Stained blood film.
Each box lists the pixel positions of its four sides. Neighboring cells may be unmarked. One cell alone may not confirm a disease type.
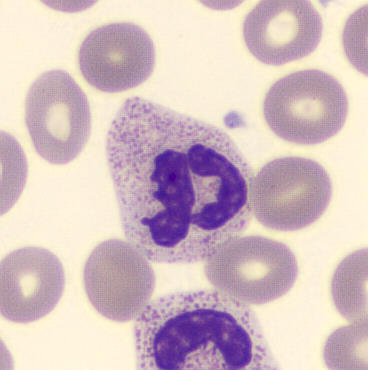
left=102, top=96, right=254, bottom=266: neutrophil